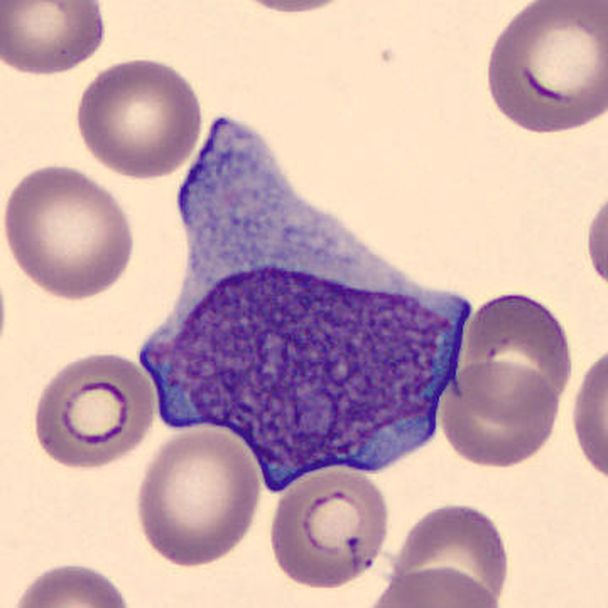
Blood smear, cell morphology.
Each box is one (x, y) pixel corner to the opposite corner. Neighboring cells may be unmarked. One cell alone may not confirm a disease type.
Myeloblast: (139, 112) to (463, 492)